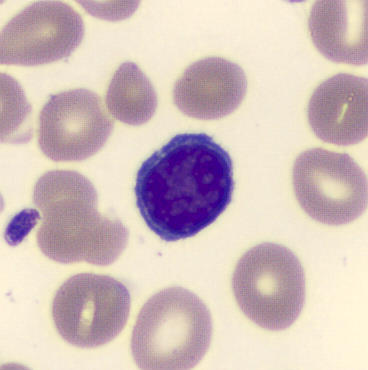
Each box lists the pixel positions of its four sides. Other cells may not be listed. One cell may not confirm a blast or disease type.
Stained blood film.
Lymphocyte: left=132, top=128, right=238, bottom=241